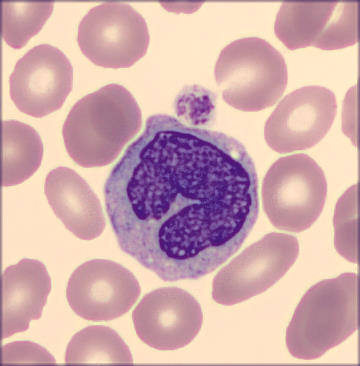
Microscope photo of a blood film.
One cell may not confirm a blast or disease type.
This is a monocyte.